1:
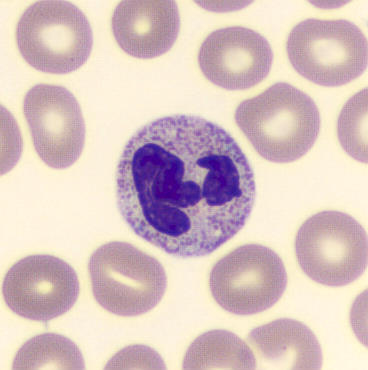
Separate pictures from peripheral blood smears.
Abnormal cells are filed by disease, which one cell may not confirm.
Neutrophil.
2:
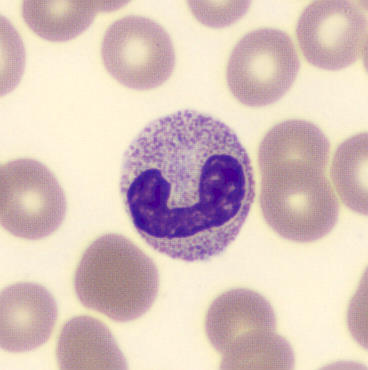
Neutrophil.
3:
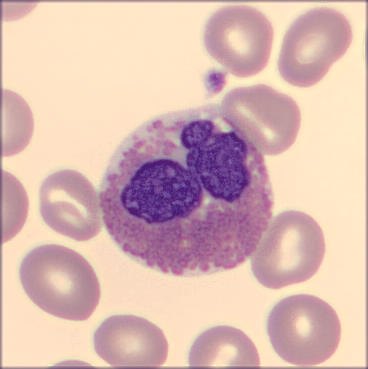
Eosinophil.
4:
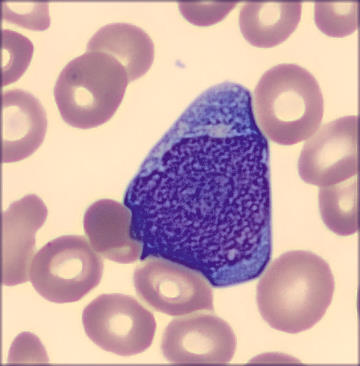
Undifferentiated blast.